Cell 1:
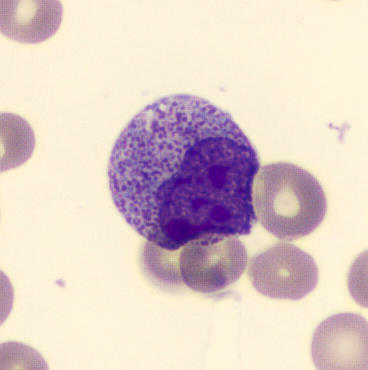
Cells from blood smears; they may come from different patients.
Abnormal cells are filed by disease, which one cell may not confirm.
Myelocyte.
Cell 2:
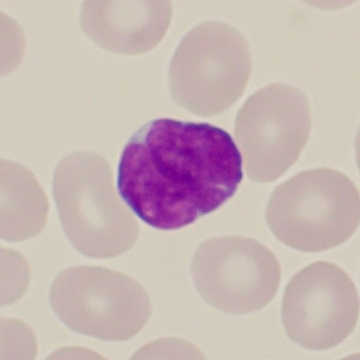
Follicular lymphoma cell.
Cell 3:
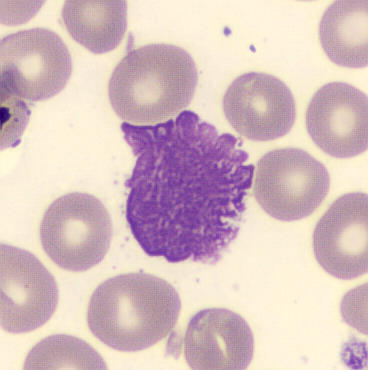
Lysed cell.
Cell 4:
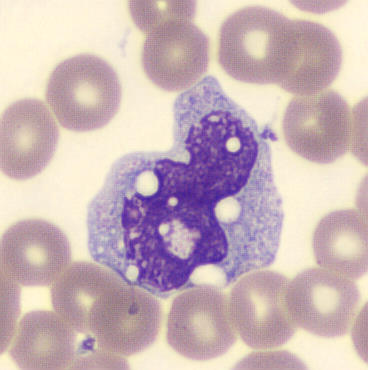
Monocyte.